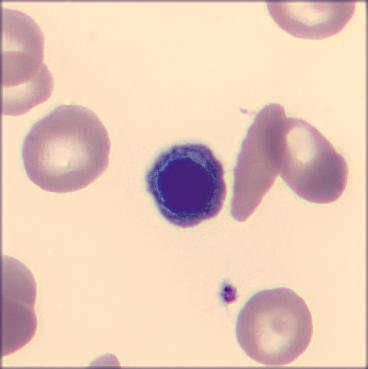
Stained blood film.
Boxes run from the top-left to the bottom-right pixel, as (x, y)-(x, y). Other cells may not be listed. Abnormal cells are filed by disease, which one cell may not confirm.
Erythroblast: (141, 140)-(227, 227)